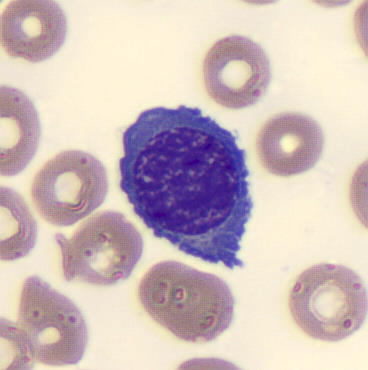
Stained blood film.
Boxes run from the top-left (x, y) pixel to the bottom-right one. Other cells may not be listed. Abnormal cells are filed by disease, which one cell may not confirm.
Erythroblast: (114, 102) to (258, 268)